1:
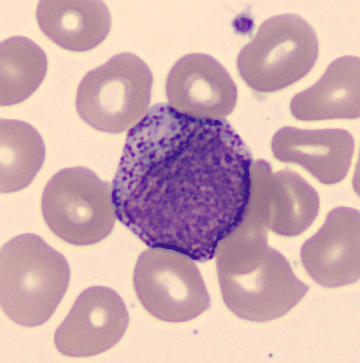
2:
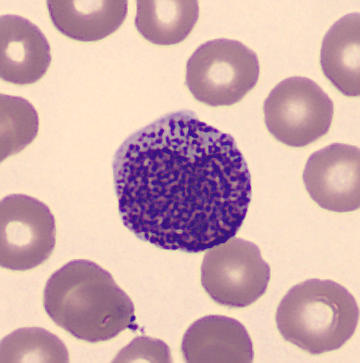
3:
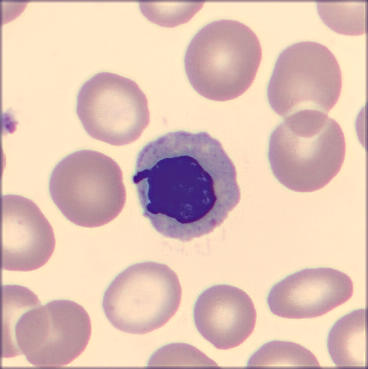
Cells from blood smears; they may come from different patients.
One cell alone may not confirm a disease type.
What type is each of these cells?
1: promyelocyte
2: myelocyte
3: erythroblast